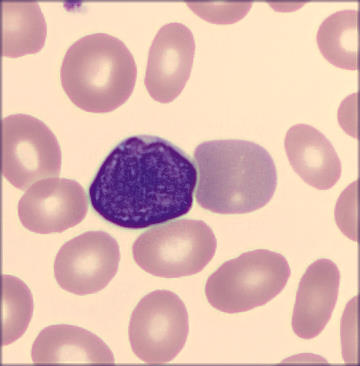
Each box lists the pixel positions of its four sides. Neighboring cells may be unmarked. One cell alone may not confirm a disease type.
Peripheral blood smear.
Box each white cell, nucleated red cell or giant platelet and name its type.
Lymphoblast: left=87, top=131, right=199, bottom=231